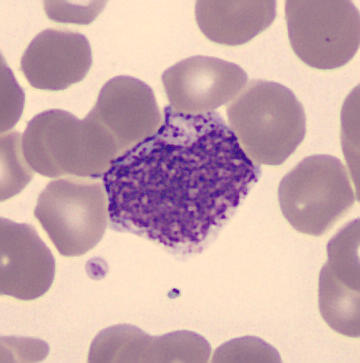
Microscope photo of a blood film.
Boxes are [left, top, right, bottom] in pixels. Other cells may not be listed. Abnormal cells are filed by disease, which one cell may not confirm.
[101, 105, 260, 260]: myelocyte